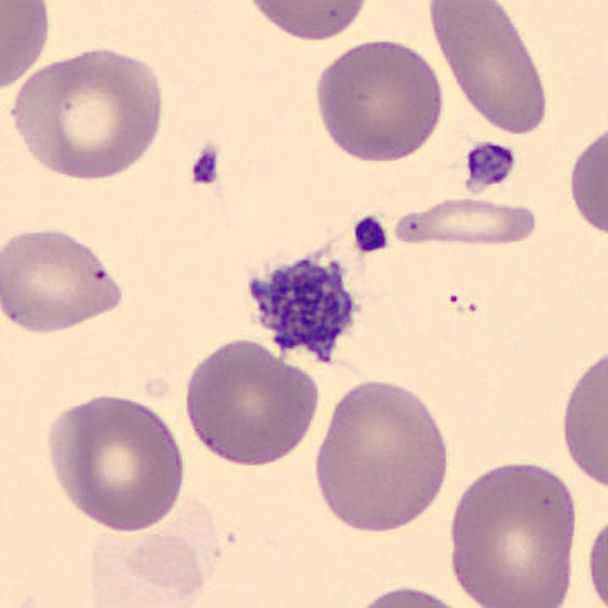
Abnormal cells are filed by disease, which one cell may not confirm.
Blood smear, cell morphology.
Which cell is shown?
The cell is a giant platelet.